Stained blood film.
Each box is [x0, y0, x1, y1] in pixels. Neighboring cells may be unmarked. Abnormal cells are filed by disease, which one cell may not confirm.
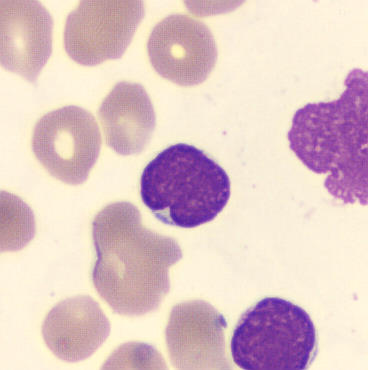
3 cells are marked: follicular lymphoma cell (2) and lysed cell (1).
[137, 140, 234, 230]: follicular lymphoma cell
[227, 294, 320, 370]: follicular lymphoma cell
[270, 51, 368, 220]: lysed cell